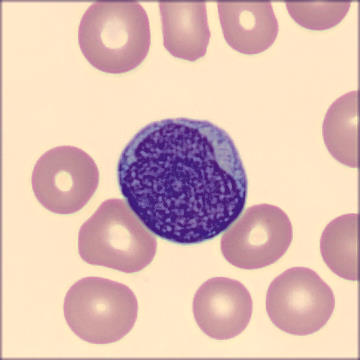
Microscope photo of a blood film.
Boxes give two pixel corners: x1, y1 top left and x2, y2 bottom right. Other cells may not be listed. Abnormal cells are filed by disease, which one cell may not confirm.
Undifferentiated blast: x1=116 y1=114 x2=251 y2=245